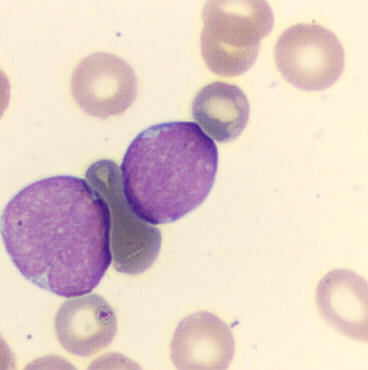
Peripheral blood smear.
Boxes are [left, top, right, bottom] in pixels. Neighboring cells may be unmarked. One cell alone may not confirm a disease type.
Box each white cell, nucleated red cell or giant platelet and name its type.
Lymphoblast: [0, 172, 113, 297]
Lymphoblast: [120, 117, 221, 226]